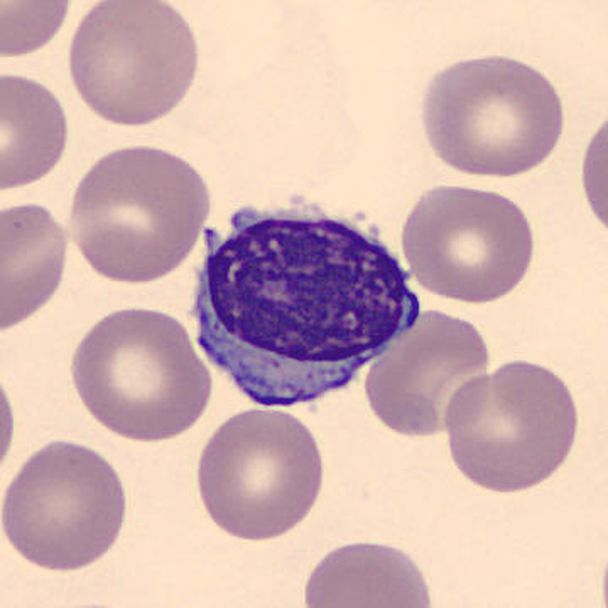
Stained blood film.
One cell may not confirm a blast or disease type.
The cell is a marginal zone lymphoma cell.